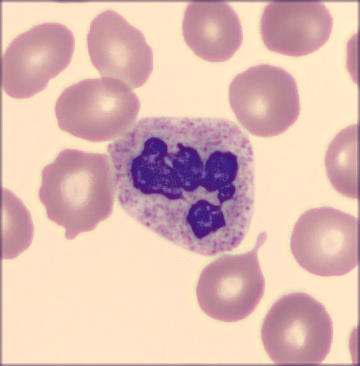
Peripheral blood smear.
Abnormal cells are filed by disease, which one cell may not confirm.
Neutrophil.